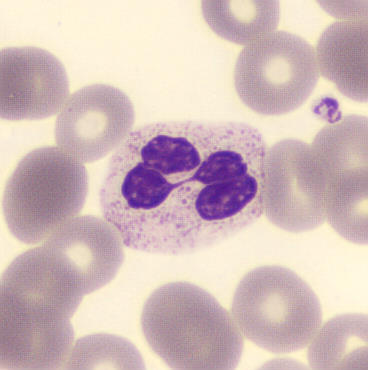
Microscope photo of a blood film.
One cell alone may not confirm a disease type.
Cell type: neutrophil.